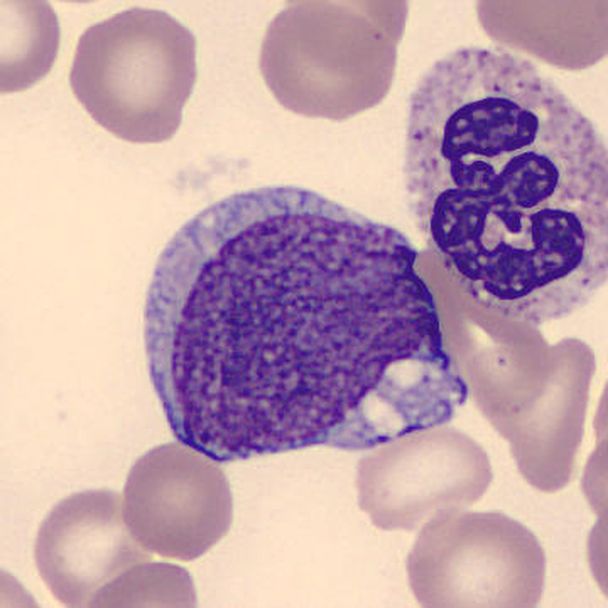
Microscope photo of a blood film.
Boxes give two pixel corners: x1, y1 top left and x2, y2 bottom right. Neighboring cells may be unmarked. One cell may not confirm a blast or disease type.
Myeloblast: x1=118 y1=208 x2=454 y2=456
Neutrophil: x1=397 y1=44 x2=608 y2=327